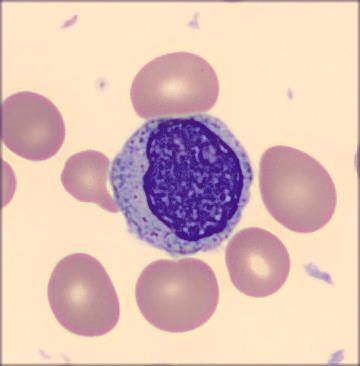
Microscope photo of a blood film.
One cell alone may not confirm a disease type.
Lymphocyte.